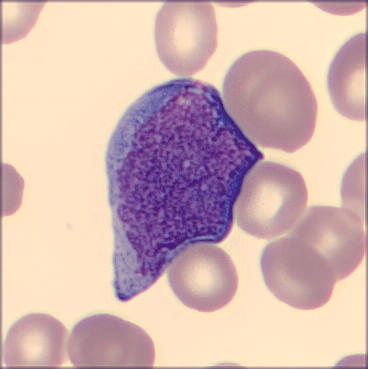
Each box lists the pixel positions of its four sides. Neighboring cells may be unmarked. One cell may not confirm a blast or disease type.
Stained blood film.
Myeloblast: left=100, top=77, right=260, bottom=303